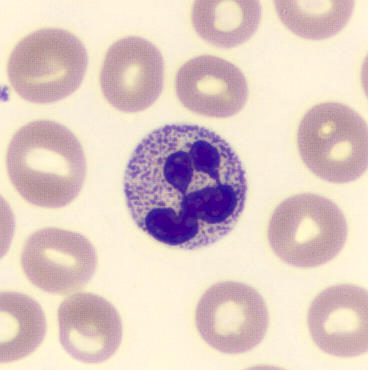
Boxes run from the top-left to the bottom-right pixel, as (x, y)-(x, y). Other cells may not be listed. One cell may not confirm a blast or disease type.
Stained blood film.
Neutrophil: (121, 120)-(251, 252)